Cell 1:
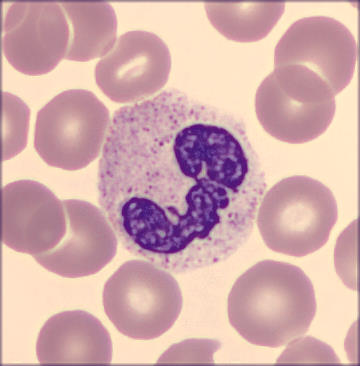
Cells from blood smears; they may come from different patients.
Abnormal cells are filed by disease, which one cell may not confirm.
Neutrophil.
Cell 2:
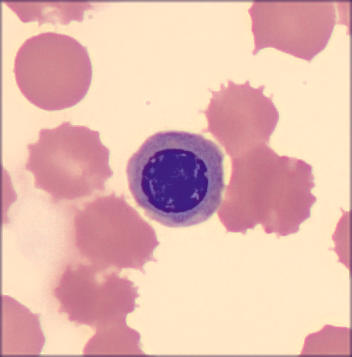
Erythroblast.
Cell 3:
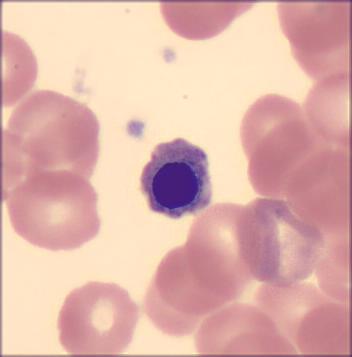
Erythroblast.